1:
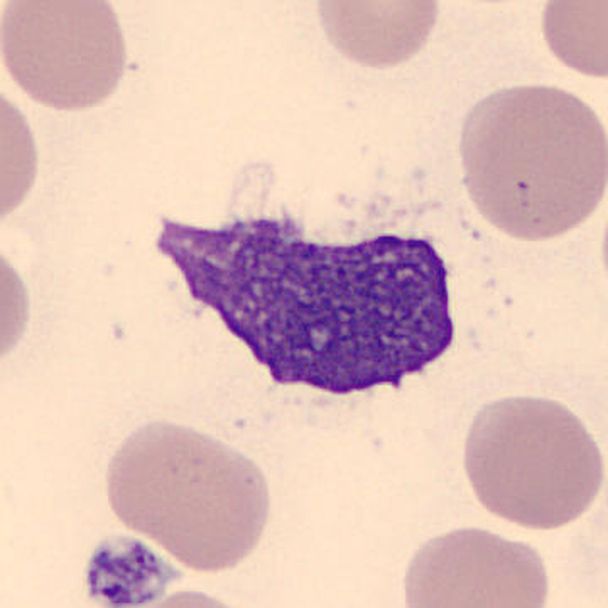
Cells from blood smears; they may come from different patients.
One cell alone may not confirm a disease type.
Lysed cell.
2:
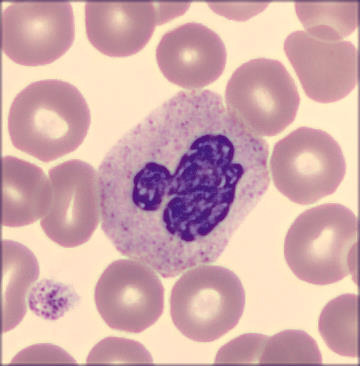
Neutrophil.